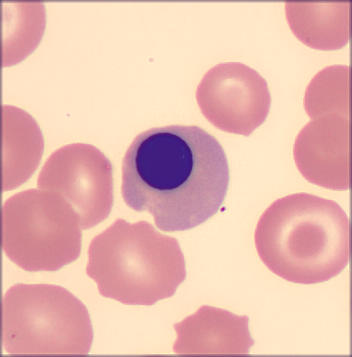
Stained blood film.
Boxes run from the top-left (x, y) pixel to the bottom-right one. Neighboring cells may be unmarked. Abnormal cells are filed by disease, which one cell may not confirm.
Erythroblast: (122, 121) to (230, 231)